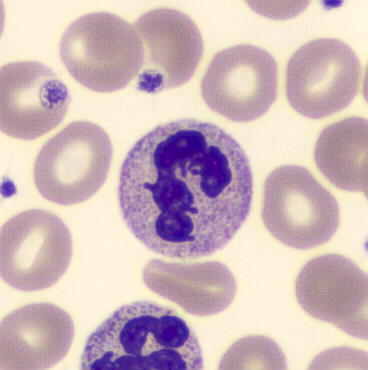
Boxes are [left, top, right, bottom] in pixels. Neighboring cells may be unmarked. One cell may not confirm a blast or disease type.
Microscope photo of a blood film.
Neutrophil: [115, 117, 257, 262]